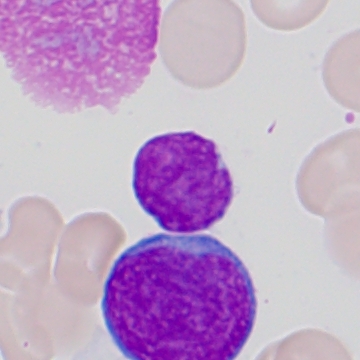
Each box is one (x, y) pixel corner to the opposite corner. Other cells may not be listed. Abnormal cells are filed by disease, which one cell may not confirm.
Microscope photo of a blood film.
Lysed cell: (1, 2) to (181, 111)
Follicular lymphoma cell: (94, 226) to (262, 360)
Follicular lymphoma cell: (127, 127) to (238, 237)
3 cells are marked: follicular lymphoma cell (2) and lysed cell (1).